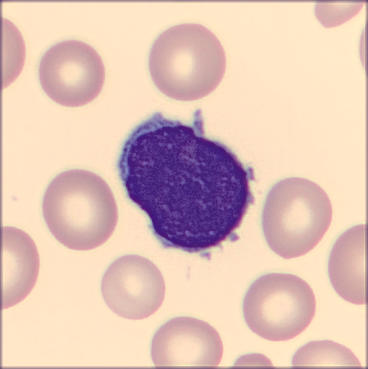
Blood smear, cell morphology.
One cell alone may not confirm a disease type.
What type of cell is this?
Sézary cell.